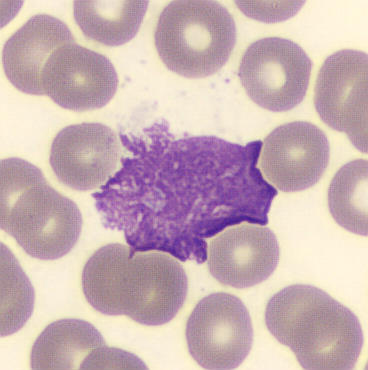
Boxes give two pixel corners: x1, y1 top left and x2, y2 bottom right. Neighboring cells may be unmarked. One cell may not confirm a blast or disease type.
Microscope photo of a blood film.
Lysed cell: x1=90 y1=119 x2=276 y2=266